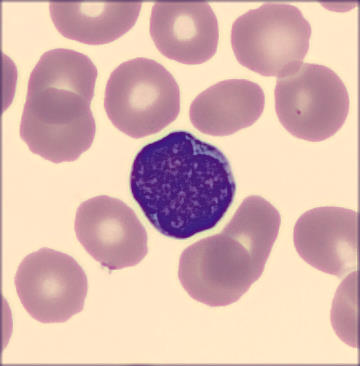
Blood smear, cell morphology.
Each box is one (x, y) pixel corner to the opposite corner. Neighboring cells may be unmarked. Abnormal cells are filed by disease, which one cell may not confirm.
Follicular lymphoma cell: (127, 128) to (237, 239)